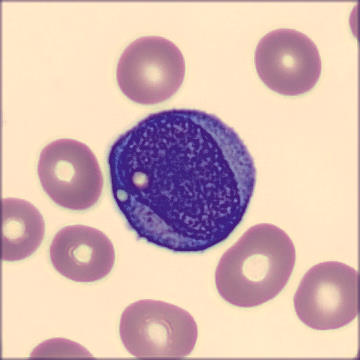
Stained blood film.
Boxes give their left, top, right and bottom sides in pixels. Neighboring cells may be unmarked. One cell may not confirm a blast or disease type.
Acute promyelocytic leukemia (AML-M3) cell: left=106, top=107, right=258, bottom=254